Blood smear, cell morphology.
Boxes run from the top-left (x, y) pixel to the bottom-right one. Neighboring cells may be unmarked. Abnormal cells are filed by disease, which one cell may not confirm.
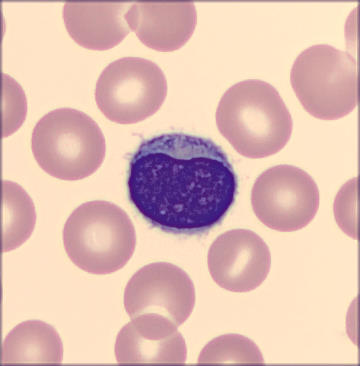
Lymphocyte: (125, 130) to (238, 237)